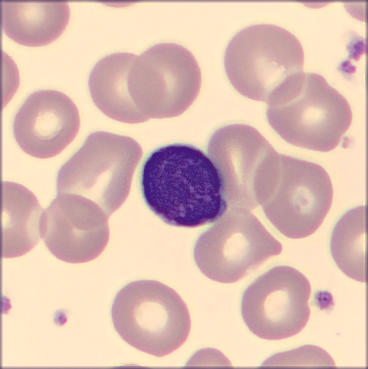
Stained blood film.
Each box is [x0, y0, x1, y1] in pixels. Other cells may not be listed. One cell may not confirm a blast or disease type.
Chronic lymphocytic leukemia cell: [137, 141, 228, 228]